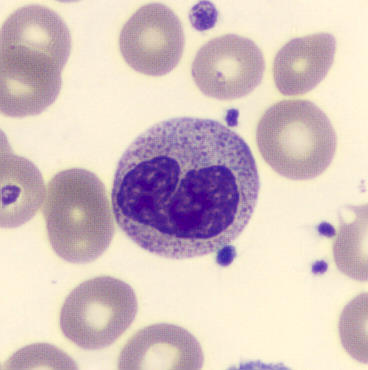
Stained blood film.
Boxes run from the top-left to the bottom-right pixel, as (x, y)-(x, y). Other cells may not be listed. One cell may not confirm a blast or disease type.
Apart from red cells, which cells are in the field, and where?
Metamyelocyte: (109, 116)-(262, 263)
Metamyelocyte: (199, 358)-(312, 369)